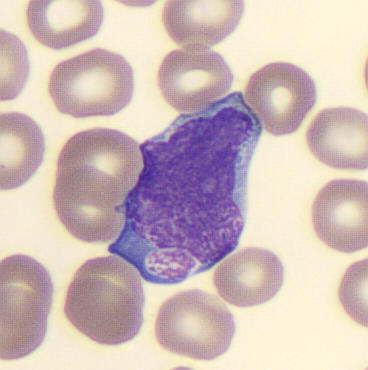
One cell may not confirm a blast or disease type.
Peripheral blood smear.
This is an undifferentiated blast.